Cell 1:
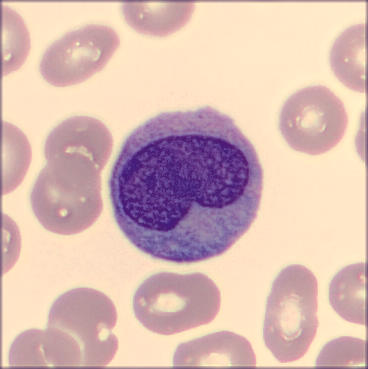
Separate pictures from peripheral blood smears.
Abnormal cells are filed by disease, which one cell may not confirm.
Monocyte.
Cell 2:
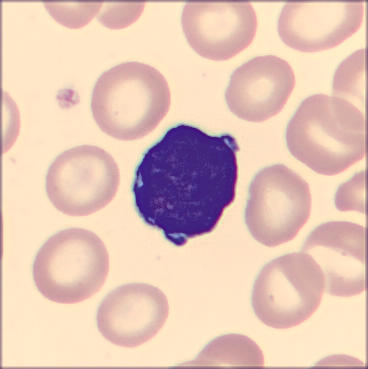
Sézary cell.
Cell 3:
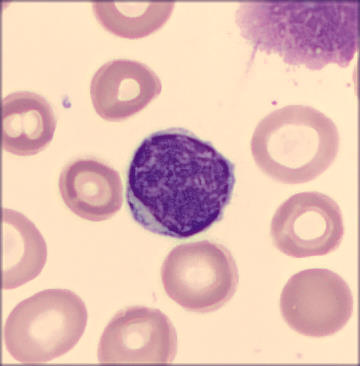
Chronic lymphocytic leukemia cell.